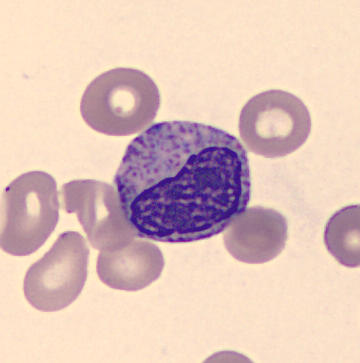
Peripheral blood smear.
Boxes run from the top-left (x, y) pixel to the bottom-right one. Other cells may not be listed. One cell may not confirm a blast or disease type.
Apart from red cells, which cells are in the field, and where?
Metamyelocyte: (112, 117) to (253, 245)